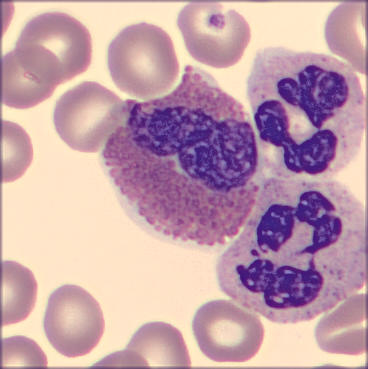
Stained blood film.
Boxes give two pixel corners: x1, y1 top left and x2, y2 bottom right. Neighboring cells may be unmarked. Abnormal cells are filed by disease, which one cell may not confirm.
Eosinophil: x1=99 y1=68 x2=263 y2=249
Neutrophil: x1=212 y1=176 x2=350 y2=321
Neutrophil: x1=233 y1=12 x2=361 y2=157
3 cells are marked: neutrophil (2) and eosinophil (1).